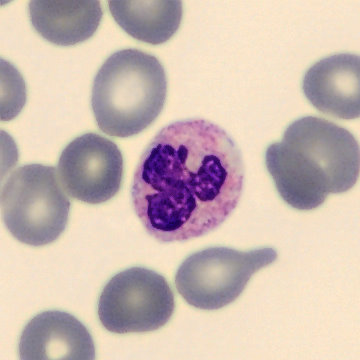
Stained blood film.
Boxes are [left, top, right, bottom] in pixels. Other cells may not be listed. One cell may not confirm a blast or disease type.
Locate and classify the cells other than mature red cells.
Neutrophil: [128, 115, 247, 246]